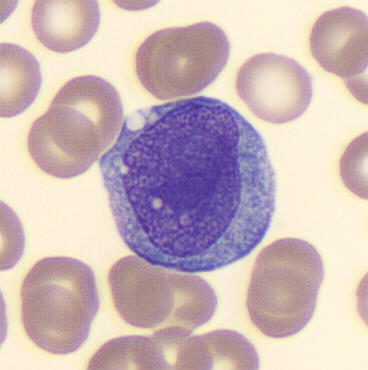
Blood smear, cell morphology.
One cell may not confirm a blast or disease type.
Classified as a monoblast.